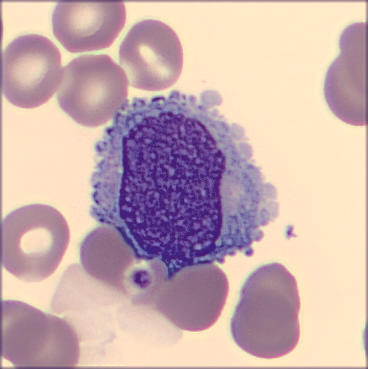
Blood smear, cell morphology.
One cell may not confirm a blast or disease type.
Lymphoblast.